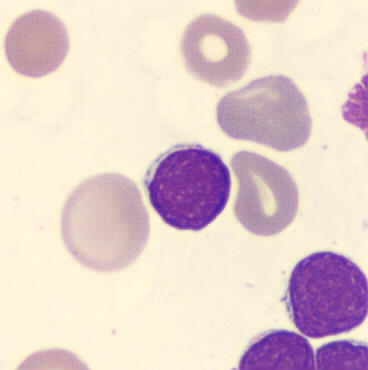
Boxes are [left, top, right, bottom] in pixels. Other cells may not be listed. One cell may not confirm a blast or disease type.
Blood smear, cell morphology.
[143, 140, 232, 233]: follicular lymphoma cell
[282, 249, 367, 339]: follicular lymphoma cell